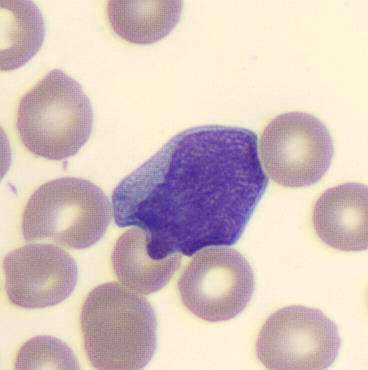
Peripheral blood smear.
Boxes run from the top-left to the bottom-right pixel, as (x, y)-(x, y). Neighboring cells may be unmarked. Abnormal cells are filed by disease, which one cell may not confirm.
Myeloblast: (108, 120)-(272, 259)